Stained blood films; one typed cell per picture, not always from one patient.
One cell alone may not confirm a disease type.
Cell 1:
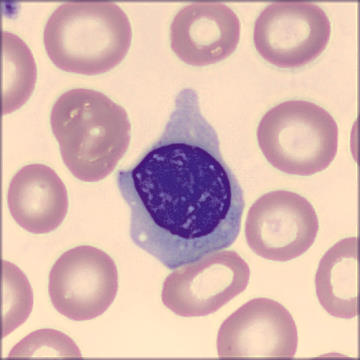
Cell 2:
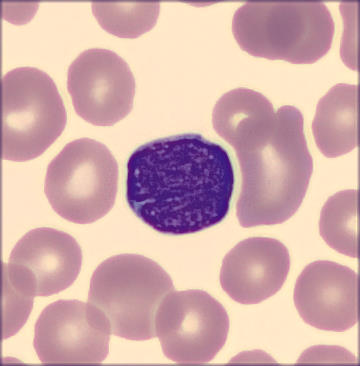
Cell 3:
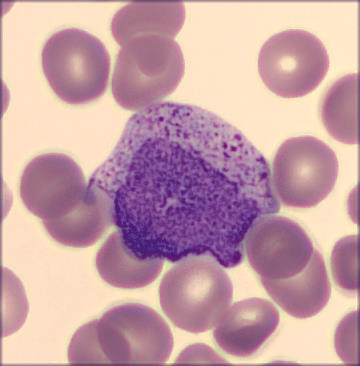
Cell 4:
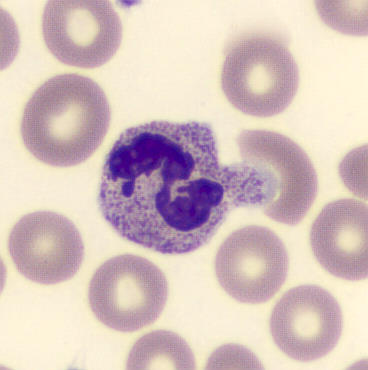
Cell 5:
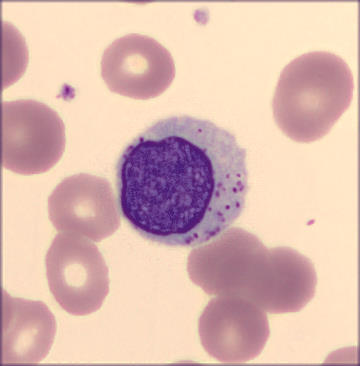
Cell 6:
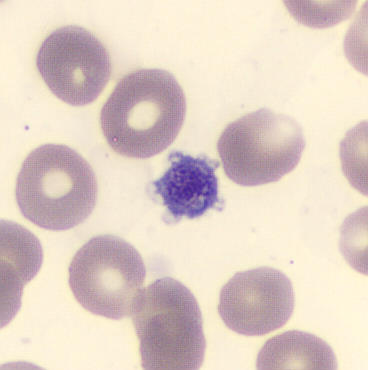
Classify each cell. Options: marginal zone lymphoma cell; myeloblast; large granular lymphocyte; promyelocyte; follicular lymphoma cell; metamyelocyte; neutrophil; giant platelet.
Cell 1: large granular lymphocyte
Cell 2: follicular lymphoma cell
Cell 3: promyelocyte
Cell 4: neutrophil
Cell 5: large granular lymphocyte
Cell 6: giant platelet